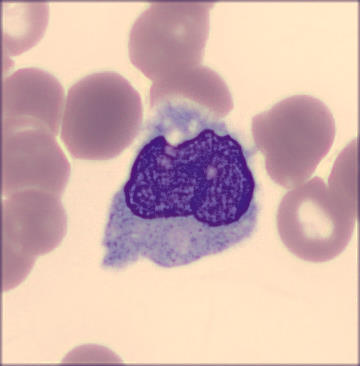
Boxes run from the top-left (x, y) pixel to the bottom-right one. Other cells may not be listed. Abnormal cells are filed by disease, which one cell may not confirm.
Stained blood film.
(100, 104) to (260, 269): monocyte